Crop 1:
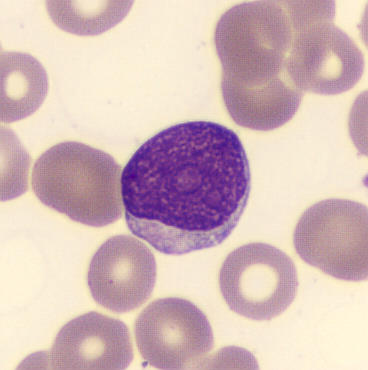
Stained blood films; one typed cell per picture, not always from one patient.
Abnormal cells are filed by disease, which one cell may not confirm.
Undifferentiated blast.
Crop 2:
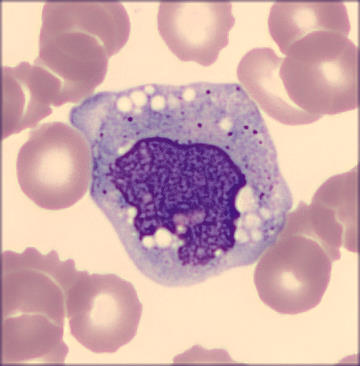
Monocyte.
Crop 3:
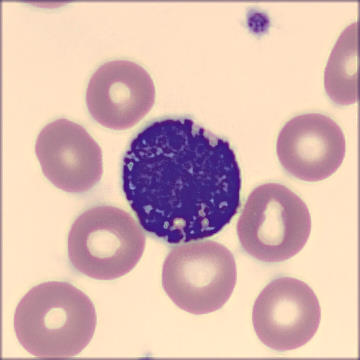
Basophil.